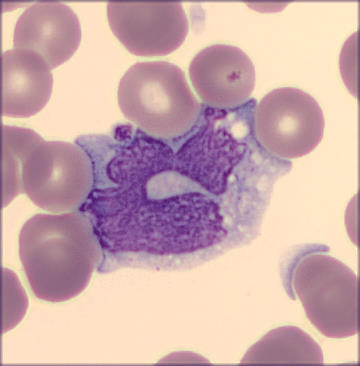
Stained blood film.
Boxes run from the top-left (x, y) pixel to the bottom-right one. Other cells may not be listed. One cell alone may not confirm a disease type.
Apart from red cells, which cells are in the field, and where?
Monocyte: (70, 101) to (286, 274)